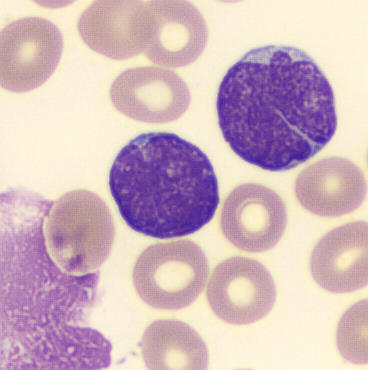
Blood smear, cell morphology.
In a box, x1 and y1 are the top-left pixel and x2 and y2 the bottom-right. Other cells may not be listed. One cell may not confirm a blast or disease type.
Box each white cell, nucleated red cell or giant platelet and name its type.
Lysed cell: x1=2 y1=186 x2=101 y2=365
Mantle cell lymphoma cell: x1=107 y1=128 x2=220 y2=240
Mantle cell lymphoma cell: x1=214 y1=42 x2=339 y2=175
3 cells are marked: mantle cell lymphoma cell (2) and lysed cell (1).